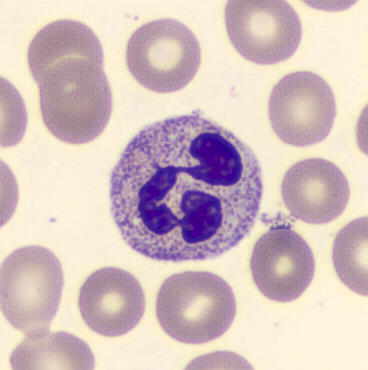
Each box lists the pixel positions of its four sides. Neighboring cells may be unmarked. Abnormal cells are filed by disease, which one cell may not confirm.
Blood smear, cell morphology.
Neutrophil: left=106, top=109, right=266, bottom=265